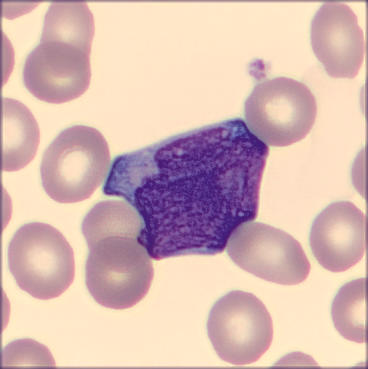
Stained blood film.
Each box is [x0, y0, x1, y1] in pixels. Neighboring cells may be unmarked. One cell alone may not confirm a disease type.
[102, 117, 269, 260]: lymphoblast